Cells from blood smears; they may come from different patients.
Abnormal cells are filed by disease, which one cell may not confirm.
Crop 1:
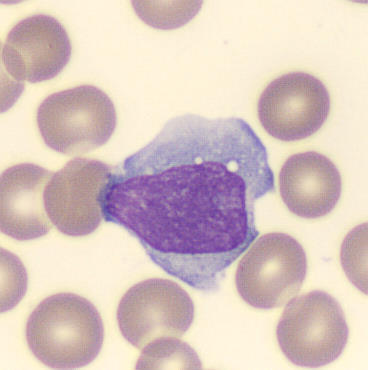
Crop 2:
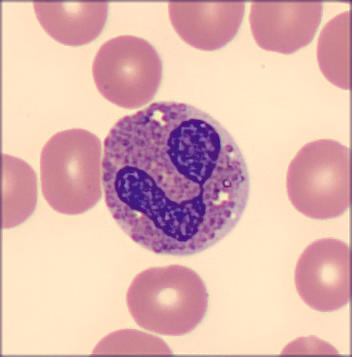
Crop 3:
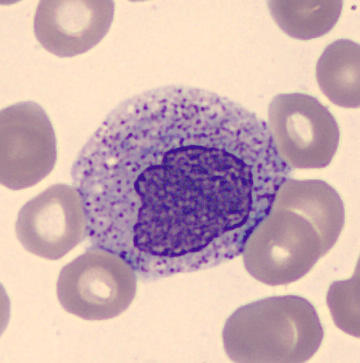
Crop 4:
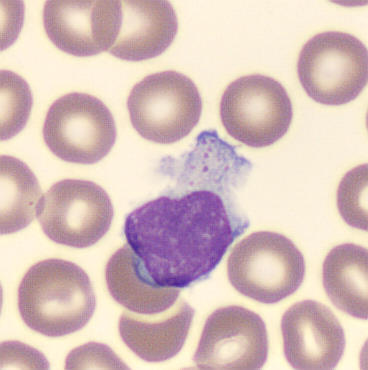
Crop 1: hyperbasophilic/activated lymphocyte
Crop 2: eosinophil
Crop 3: myelocyte
Crop 4: large granular lymphocyte